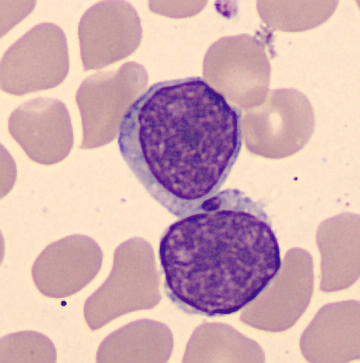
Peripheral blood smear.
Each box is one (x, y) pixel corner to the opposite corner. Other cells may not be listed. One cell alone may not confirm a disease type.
Mantle cell lymphoma cell: (117, 77) to (243, 217)
Mantle cell lymphoma cell: (156, 187) to (282, 317)